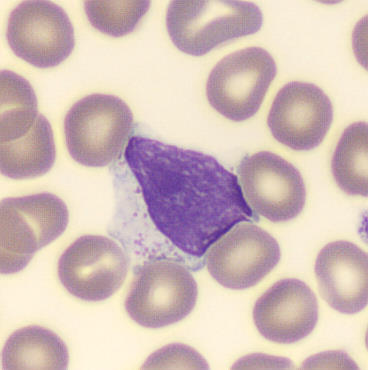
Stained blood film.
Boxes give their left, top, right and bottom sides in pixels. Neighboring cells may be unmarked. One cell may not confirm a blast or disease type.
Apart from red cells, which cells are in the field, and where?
Large granular lymphocyte: left=105, top=130, right=253, bottom=271